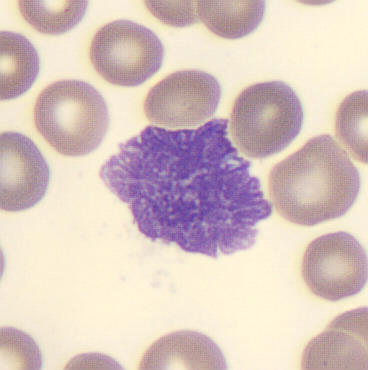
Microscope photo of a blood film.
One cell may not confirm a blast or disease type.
Classified as a lysed cell.